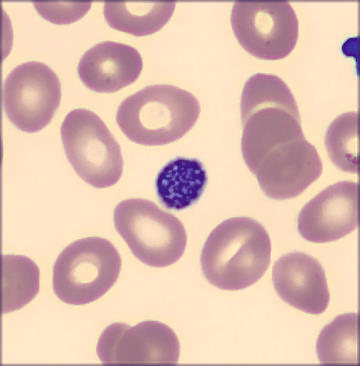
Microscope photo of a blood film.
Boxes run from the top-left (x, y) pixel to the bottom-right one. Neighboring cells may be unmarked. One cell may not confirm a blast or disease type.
Giant platelet: (147, 151) to (197, 208)